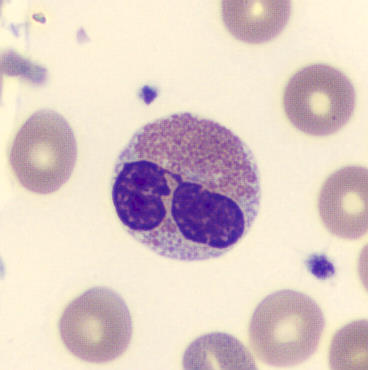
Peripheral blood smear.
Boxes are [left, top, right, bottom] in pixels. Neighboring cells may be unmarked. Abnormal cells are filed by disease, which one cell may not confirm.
[109, 111, 263, 265]: eosinophil